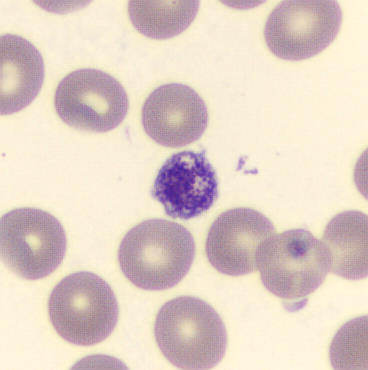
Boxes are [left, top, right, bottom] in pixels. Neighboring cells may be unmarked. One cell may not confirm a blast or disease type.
Microscope photo of a blood film.
Giant platelet: [150, 149, 220, 219]